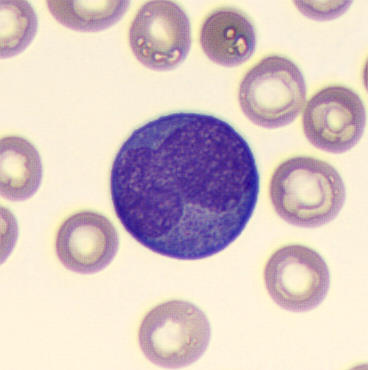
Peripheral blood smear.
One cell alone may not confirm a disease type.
Classified as an acute promyelocytic leukemia (AML-M3) cell.